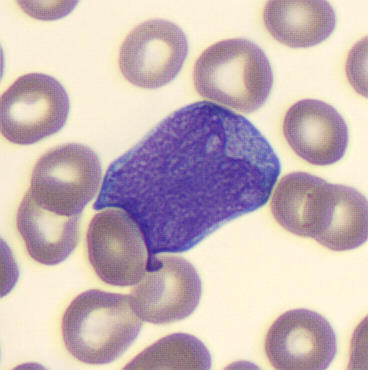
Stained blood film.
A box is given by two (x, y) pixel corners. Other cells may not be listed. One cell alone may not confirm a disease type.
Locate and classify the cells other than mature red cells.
Myeloblast: (93, 98)-(284, 255)